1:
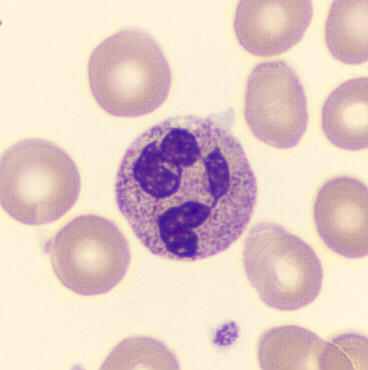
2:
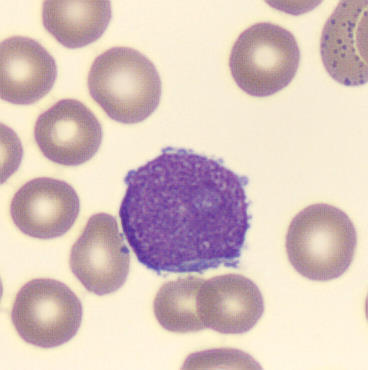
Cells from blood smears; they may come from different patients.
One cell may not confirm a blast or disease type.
1: neutrophil
2: undifferentiated blast